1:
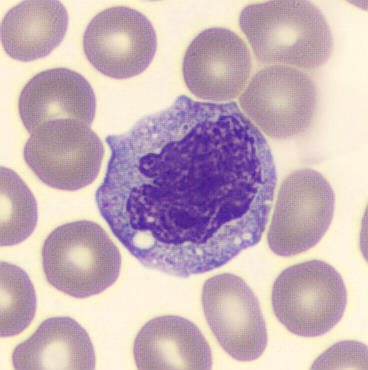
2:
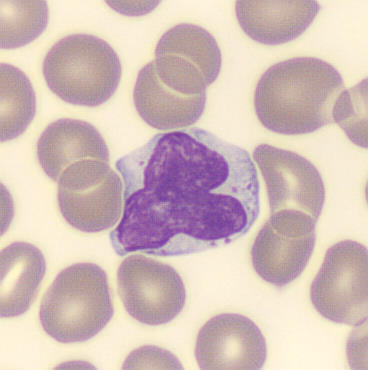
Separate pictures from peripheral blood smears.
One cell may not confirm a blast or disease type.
1: monocyte
2: large granular lymphocyte